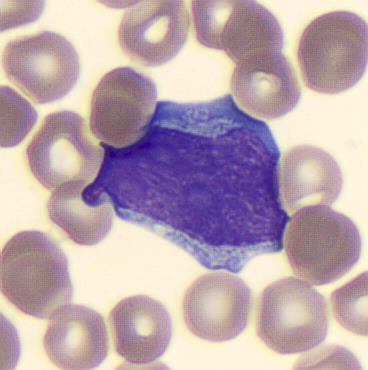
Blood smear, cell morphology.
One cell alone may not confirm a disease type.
Classified as an undifferentiated blast.